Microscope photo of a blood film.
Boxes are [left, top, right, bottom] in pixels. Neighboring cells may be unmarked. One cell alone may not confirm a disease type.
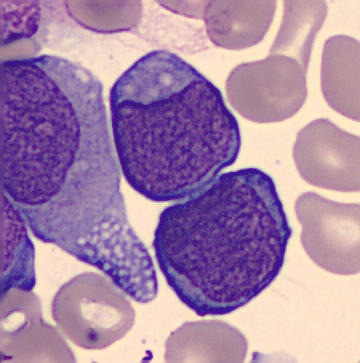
Myeloblast: [105, 49, 241, 203]
Myeloblast: [153, 170, 292, 318]